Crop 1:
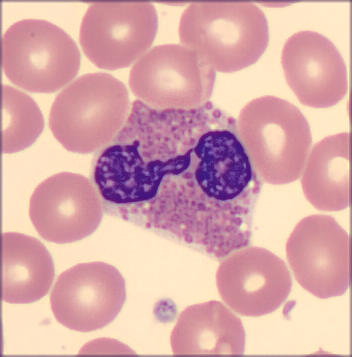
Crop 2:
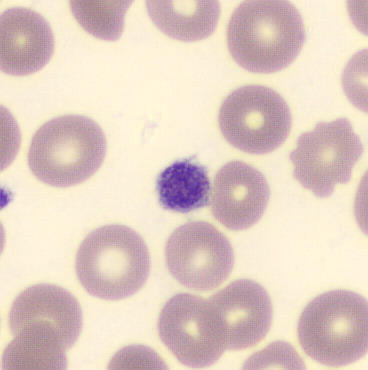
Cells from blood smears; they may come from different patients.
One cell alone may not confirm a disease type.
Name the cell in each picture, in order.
Crop 1: eosinophil
Crop 2: giant platelet